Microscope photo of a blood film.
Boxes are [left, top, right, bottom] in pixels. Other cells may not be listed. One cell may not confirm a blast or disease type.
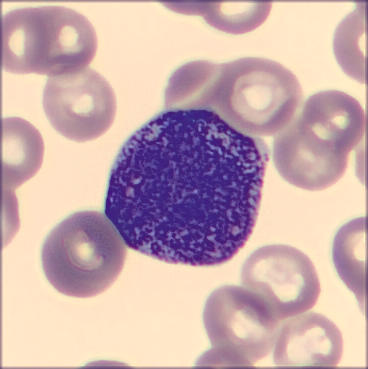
Myelocyte: [101, 104, 268, 268]